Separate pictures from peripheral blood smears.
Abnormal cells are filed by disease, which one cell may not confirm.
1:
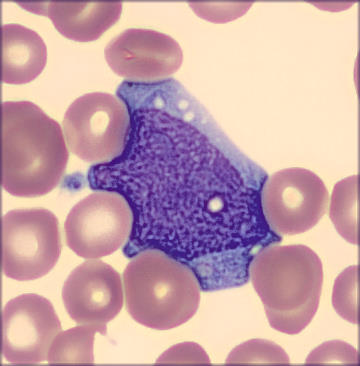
Myeloblast.
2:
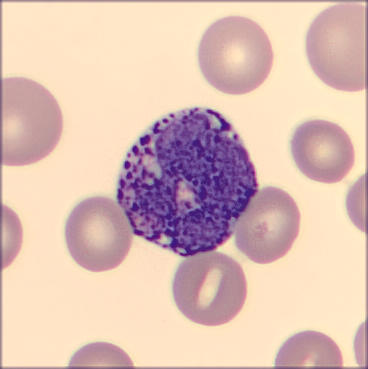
Basophil.